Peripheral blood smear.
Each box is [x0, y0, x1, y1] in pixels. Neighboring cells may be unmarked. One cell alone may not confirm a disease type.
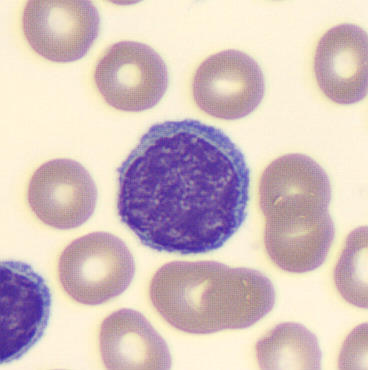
Chronic lymphocytic leukemia cell: [0, 253, 55, 366]
Chronic lymphocytic leukemia cell: [112, 117, 254, 259]